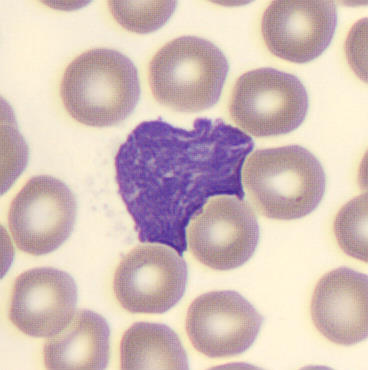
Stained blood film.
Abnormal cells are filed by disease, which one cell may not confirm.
Cell type: lysed cell.